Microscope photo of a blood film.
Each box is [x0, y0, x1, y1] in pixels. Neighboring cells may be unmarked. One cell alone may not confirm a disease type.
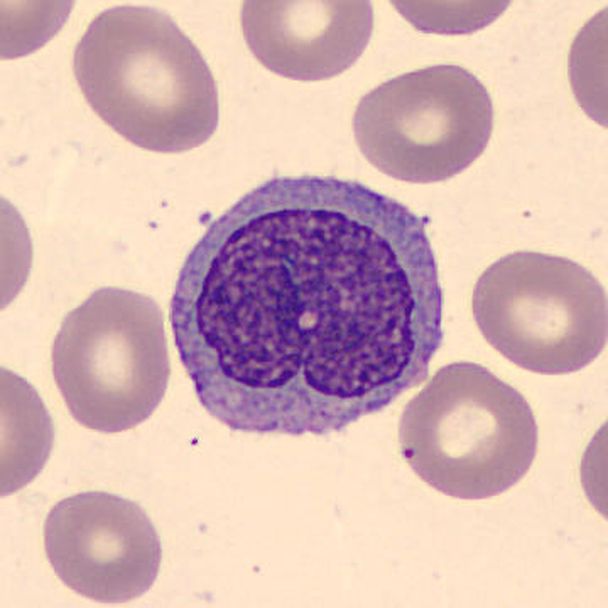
[168, 173, 447, 438]: monocyte